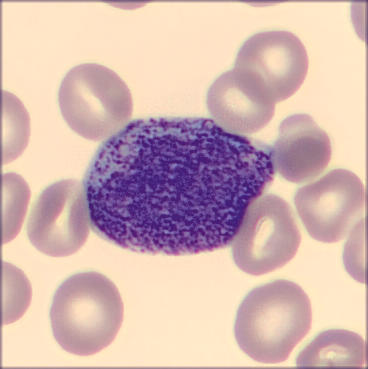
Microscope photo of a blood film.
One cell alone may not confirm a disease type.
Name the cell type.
Myelocyte.